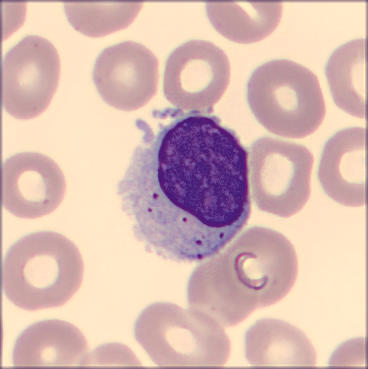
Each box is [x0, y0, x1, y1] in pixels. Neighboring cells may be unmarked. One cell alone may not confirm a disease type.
Blood smear, cell morphology.
Large granular lymphocyte: [117, 109, 254, 263]